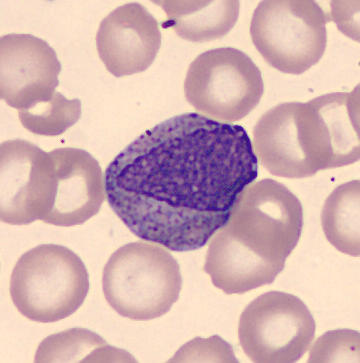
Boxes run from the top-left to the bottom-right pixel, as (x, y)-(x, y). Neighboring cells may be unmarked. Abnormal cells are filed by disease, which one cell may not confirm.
Microscope photo of a blood film.
Myelocyte: (102, 111)-(257, 254)